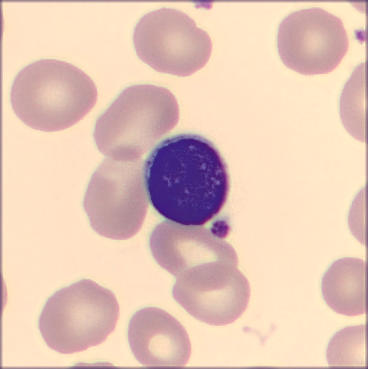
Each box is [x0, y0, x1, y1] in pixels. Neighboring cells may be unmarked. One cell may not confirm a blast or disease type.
Stained blood film.
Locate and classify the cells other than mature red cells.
Chronic lymphocytic leukemia cell: [141, 130, 230, 224]